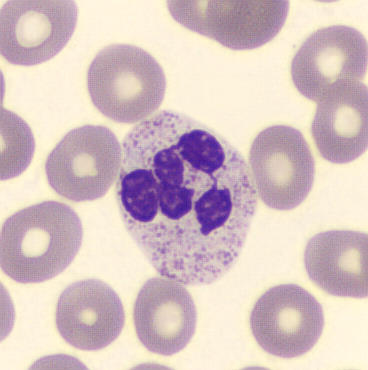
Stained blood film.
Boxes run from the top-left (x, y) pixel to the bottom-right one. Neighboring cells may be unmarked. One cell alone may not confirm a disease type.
(114, 108) to (259, 288): neutrophil